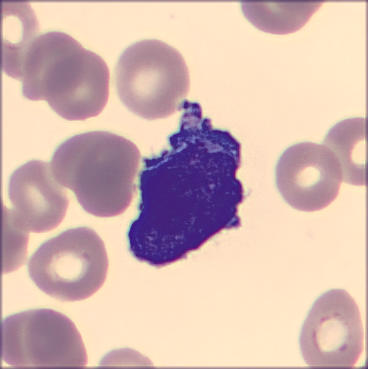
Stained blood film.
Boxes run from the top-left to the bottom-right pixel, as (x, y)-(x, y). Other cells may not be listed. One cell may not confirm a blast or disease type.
(128, 102)-(245, 267): acute promyelocytic leukemia (AML-M3) cell